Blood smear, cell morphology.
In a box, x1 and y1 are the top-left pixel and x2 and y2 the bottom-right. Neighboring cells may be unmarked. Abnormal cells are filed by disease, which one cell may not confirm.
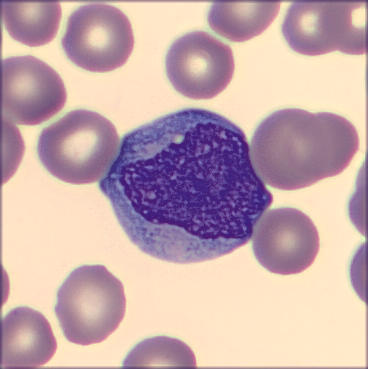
x1=98 y1=106 x2=272 y2=266: lymphoblast